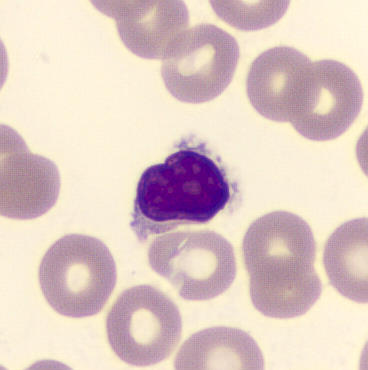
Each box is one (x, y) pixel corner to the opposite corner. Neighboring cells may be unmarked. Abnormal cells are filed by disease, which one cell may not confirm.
Microscope photo of a blood film.
Sézary cell: (129, 134) to (234, 240)